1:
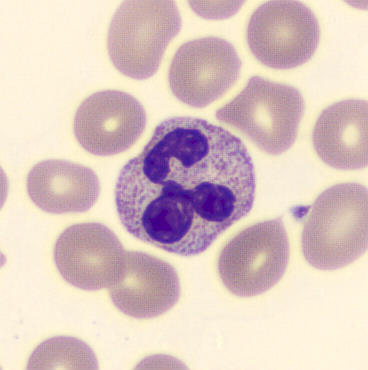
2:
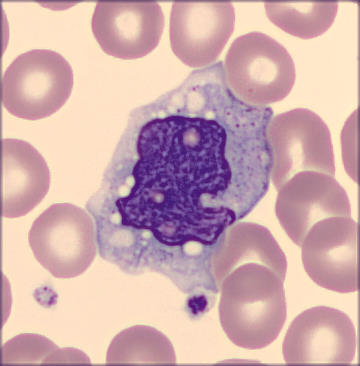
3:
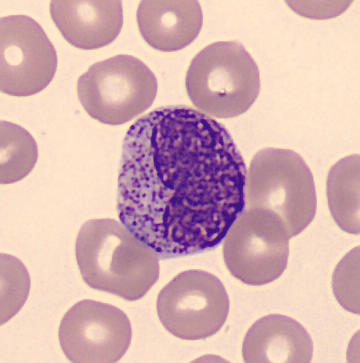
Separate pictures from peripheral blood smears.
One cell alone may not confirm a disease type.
1: neutrophil
2: monocyte
3: metamyelocyte